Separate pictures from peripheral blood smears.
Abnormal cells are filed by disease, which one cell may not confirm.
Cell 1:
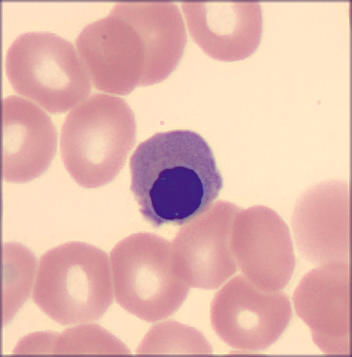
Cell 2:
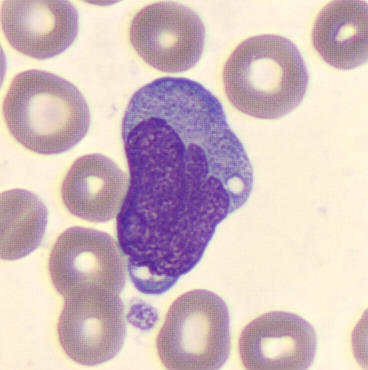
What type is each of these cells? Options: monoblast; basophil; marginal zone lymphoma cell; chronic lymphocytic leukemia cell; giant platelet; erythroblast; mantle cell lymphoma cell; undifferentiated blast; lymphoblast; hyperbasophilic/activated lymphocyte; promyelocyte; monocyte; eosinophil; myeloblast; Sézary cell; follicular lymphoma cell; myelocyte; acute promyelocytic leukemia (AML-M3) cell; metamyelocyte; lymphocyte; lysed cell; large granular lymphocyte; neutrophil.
Cell 1: erythroblast
Cell 2: myeloblast